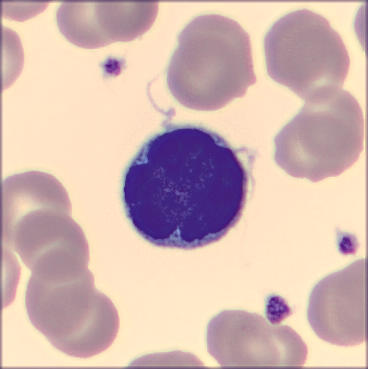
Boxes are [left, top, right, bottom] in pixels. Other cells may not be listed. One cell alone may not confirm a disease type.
Microscope photo of a blood film.
Sézary cell: [118, 122, 250, 252]